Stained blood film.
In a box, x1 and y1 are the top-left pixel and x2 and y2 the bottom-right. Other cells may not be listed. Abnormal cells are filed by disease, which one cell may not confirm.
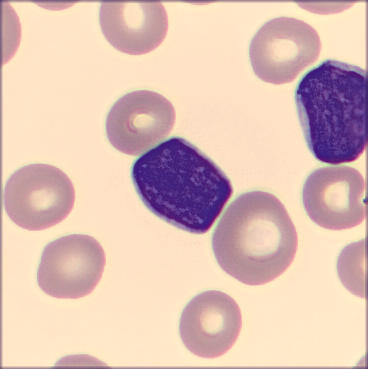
Chronic lymphocytic leukemia cell: x1=129 y1=135 x2=231 y2=233
Chronic lymphocytic leukemia cell: x1=293 y1=58 x2=366 y2=164